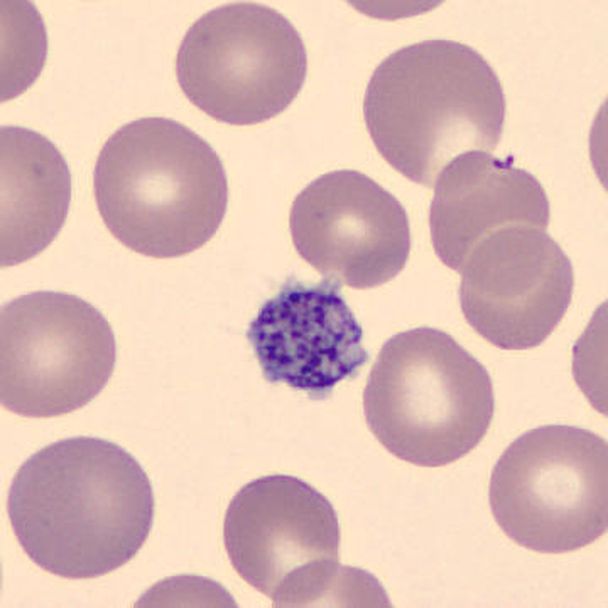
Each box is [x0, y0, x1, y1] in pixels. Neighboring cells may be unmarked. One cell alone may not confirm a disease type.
Blood smear, cell morphology.
Giant platelet: [245, 285, 368, 397]